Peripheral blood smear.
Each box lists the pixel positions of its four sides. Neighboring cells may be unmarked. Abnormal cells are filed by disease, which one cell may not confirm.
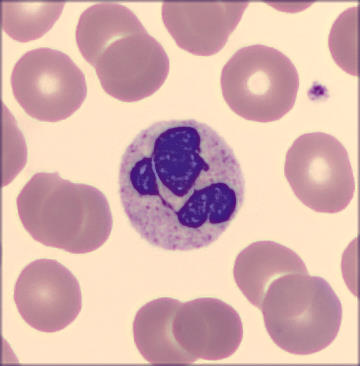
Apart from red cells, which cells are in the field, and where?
Neutrophil: left=117, top=117, right=245, bottom=252